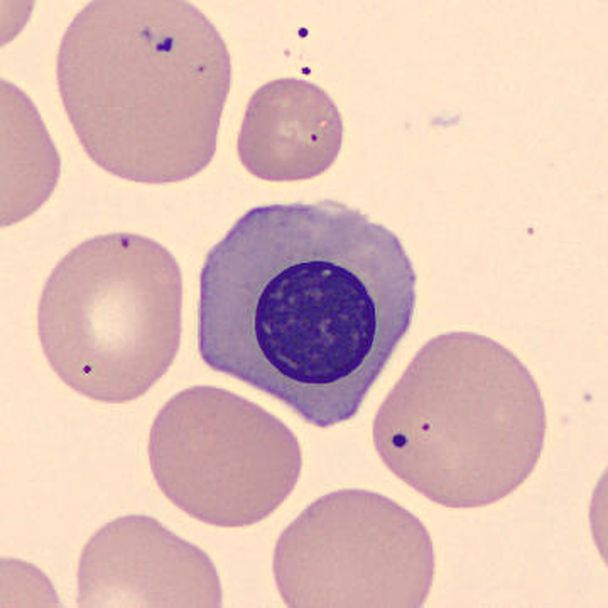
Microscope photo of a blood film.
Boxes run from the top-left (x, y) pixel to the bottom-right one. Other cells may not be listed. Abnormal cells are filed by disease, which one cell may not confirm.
Erythroblast: (194, 197) to (420, 430)